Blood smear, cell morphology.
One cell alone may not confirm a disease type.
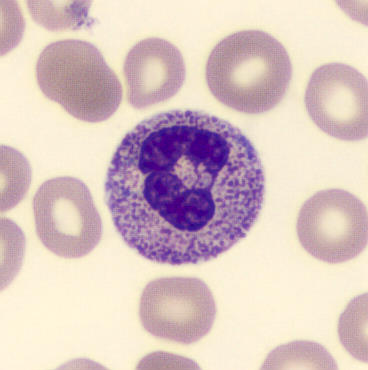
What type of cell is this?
Neutrophil.